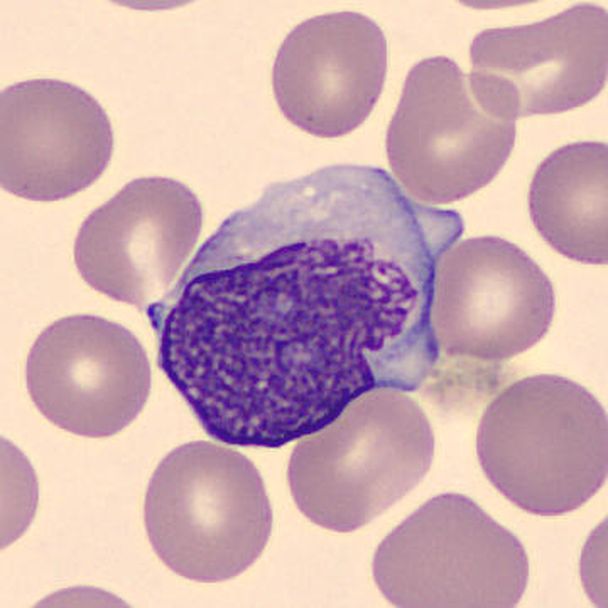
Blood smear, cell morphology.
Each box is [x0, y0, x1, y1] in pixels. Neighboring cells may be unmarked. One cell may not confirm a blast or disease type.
Hyperbasophilic/activated lymphocyte: [152, 161, 437, 452]